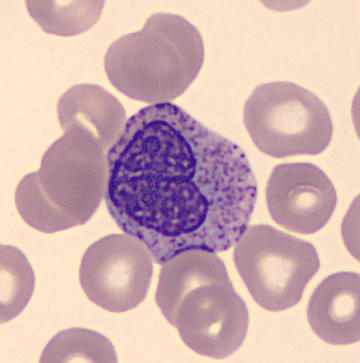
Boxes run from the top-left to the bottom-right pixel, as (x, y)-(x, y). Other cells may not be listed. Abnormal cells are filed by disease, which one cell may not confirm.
Blood smear, cell morphology.
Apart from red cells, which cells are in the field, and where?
Myelocyte: (102, 102)-(257, 265)